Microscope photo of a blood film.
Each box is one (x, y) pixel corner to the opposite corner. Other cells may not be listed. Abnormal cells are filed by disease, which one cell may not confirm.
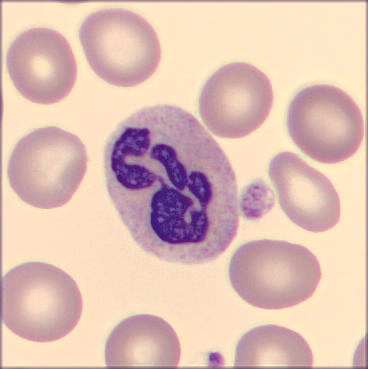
(103, 103) to (241, 266): neutrophil